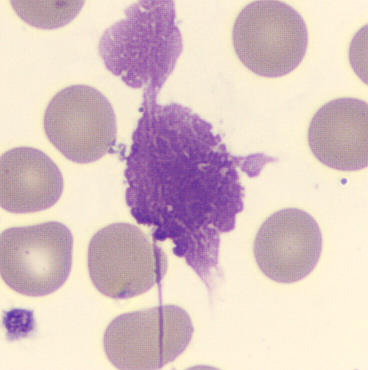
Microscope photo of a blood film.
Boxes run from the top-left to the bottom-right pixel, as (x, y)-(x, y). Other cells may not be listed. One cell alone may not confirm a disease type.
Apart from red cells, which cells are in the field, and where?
Lysed cell: (106, 14)-(234, 261)